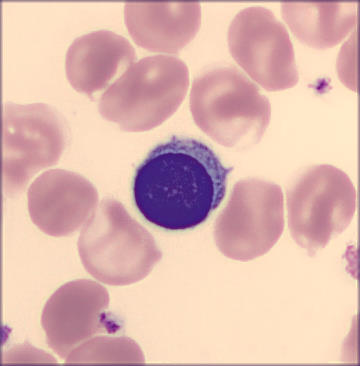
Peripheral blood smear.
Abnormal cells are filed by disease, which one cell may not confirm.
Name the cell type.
This is a lymphocyte.